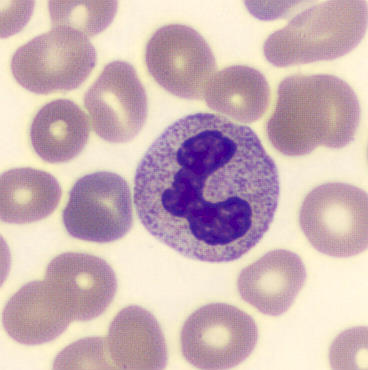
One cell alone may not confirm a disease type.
Peripheral blood smear.
Neutrophil.